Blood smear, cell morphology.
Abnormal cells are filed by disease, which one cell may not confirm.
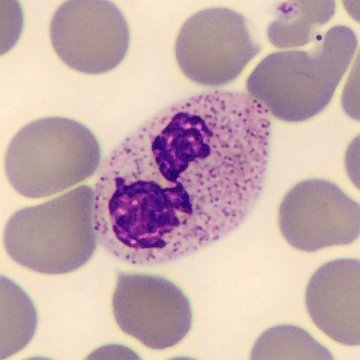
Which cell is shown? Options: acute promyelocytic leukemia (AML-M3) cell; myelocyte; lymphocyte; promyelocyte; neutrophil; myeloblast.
The cell is a neutrophil.